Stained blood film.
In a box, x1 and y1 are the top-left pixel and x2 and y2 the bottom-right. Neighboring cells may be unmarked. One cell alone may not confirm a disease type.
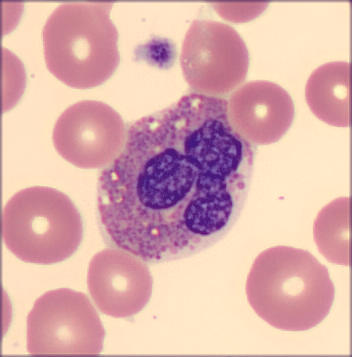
x1=95 y1=94 x2=256 y2=264: eosinophil